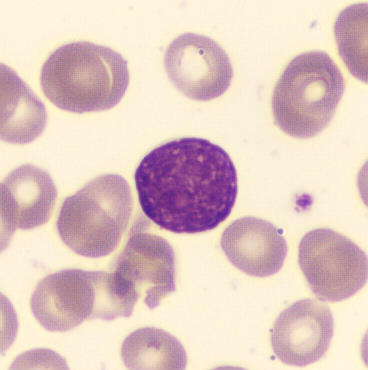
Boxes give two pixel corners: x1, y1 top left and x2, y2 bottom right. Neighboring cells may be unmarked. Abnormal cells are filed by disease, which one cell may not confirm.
Peripheral blood smear.
Lymphoblast: x1=132 y1=133 x2=241 y2=236